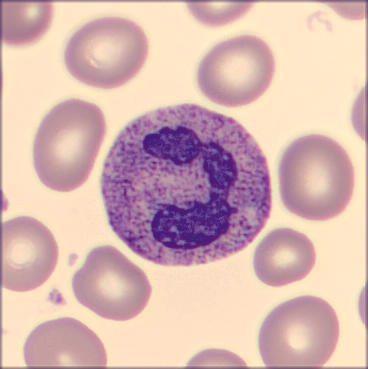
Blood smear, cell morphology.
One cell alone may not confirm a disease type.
Neutrophil.